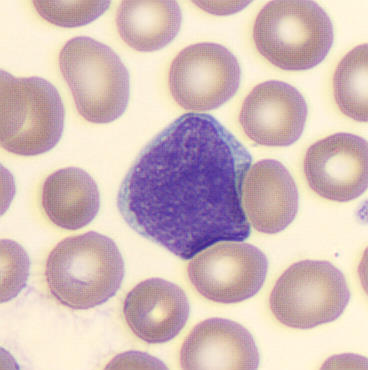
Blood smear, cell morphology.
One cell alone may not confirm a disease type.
Mantle cell lymphoma cell.